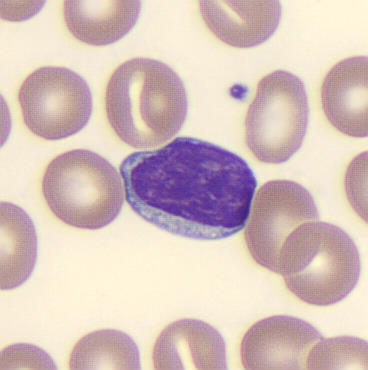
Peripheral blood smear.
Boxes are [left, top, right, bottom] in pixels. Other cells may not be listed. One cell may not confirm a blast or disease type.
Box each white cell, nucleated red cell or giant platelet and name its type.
Chronic lymphocytic leukemia cell: [116, 132, 260, 244]